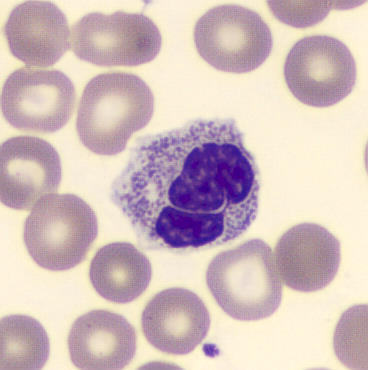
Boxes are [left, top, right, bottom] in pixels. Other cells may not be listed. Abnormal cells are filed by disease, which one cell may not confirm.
Blood smear, cell morphology.
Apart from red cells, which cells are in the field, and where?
Neutrophil: [111, 116, 265, 254]